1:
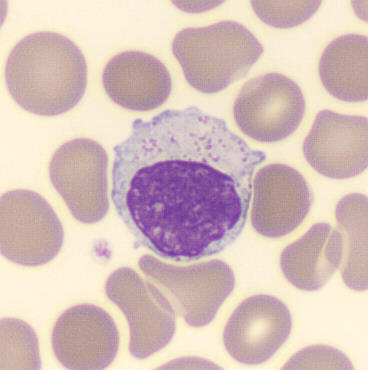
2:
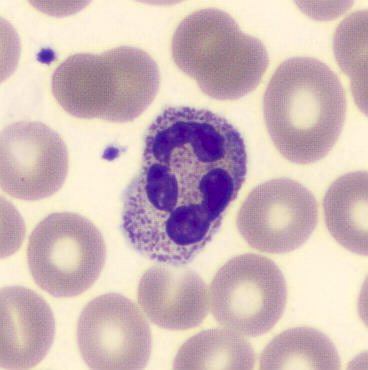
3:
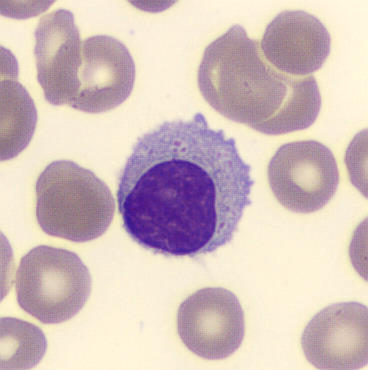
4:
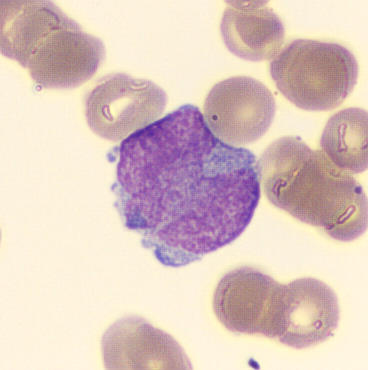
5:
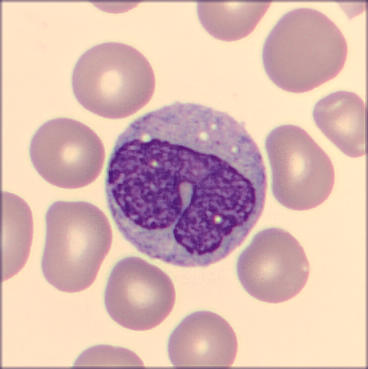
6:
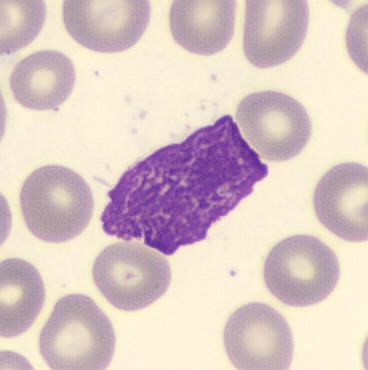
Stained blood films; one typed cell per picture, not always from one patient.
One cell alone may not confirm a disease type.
1: large granular lymphocyte
2: neutrophil
3: hyperbasophilic/activated lymphocyte
4: acute promyelocytic leukemia (AML-M3) cell
5: monocyte
6: lysed cell